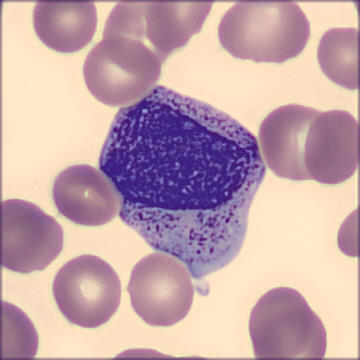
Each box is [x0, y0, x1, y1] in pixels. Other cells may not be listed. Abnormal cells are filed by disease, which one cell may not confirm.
Peripheral blood smear.
Acute promyelocytic leukemia (AML-M3) cell: [99, 85, 264, 280]